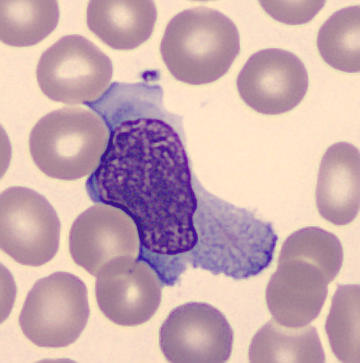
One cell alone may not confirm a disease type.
Microscope photo of a blood film.
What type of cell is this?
Hyperbasophilic/activated lymphocyte.